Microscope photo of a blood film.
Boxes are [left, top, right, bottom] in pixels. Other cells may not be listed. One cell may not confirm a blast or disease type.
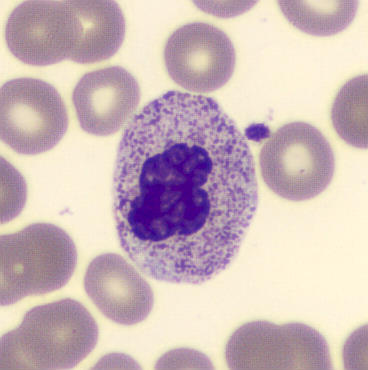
[109, 89, 260, 285]: neutrophil